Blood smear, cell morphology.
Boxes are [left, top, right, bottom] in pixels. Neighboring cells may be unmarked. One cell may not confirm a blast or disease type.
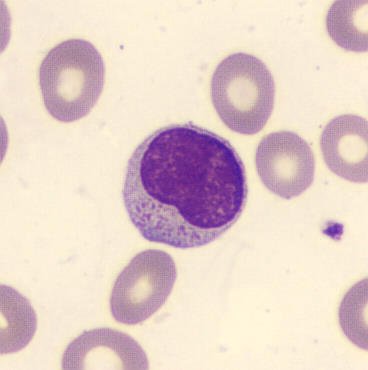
Large granular lymphocyte: [120, 121, 249, 250]